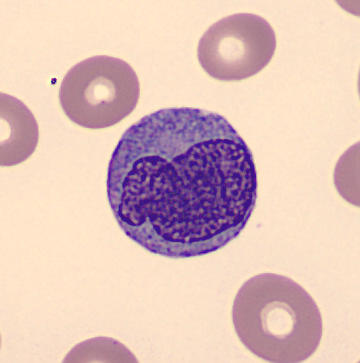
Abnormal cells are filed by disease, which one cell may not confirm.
Peripheral blood smear.
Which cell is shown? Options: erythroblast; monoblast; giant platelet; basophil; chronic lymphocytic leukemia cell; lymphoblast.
The cell is a monoblast.